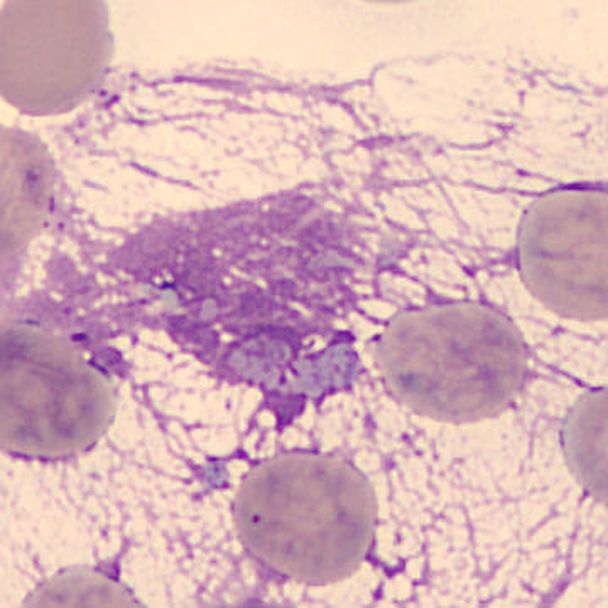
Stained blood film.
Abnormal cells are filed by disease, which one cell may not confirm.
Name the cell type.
The cell is a lysed cell.